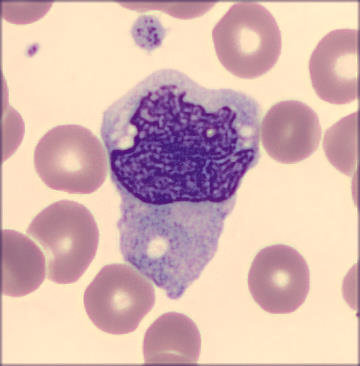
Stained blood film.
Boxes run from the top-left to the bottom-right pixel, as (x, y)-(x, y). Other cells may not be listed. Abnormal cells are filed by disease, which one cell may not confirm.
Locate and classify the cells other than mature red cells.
Monocyte: (103, 66)-(261, 300)